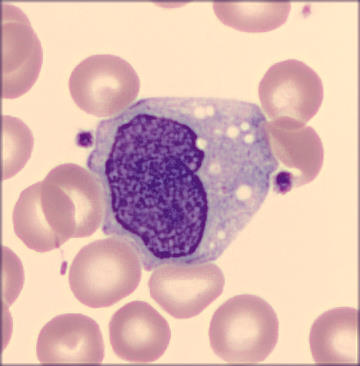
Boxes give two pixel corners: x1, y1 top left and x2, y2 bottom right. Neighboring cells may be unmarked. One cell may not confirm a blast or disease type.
Stained blood film.
x1=84 y1=91 x2=278 y2=274: monocyte